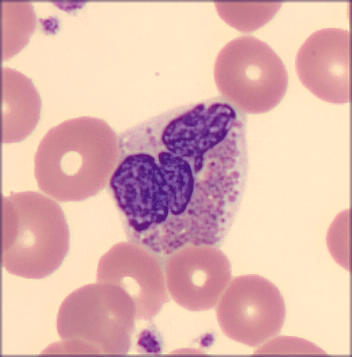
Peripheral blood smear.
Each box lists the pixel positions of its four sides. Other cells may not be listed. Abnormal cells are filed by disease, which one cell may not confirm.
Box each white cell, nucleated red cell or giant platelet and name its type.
Eosinophil: left=109, top=100, right=250, bottom=257